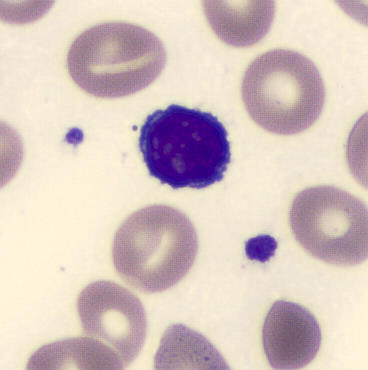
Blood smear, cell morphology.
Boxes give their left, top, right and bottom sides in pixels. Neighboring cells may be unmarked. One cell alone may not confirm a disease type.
Lymphocyte: left=137, top=100, right=232, bottom=191